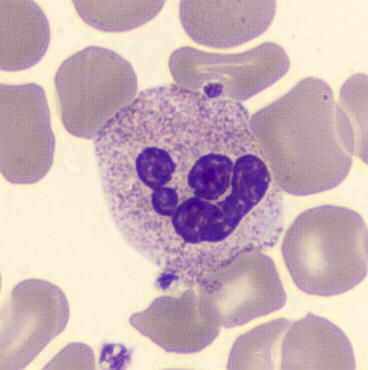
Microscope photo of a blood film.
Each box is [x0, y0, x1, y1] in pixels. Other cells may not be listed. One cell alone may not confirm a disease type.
Neutrophil: [94, 77, 285, 293]